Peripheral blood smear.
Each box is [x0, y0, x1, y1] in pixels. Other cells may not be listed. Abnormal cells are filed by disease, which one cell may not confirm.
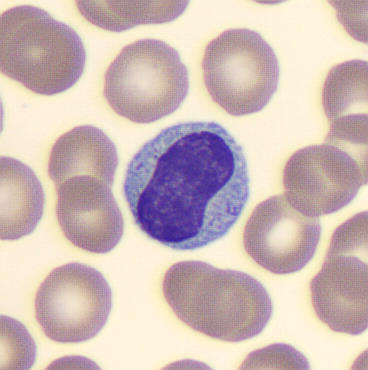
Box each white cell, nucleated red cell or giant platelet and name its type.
Large granular lymphocyte: [122, 117, 253, 253]